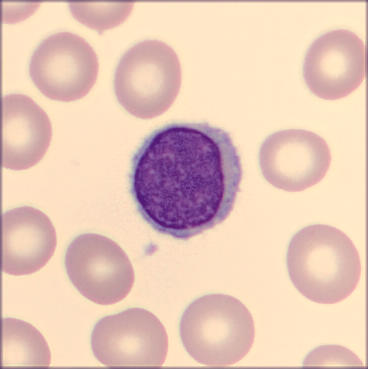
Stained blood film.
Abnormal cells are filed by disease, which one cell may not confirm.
Marginal zone lymphoma cell.